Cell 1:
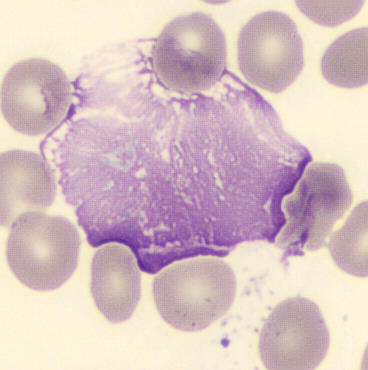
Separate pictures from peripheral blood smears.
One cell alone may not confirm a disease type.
Lysed cell.
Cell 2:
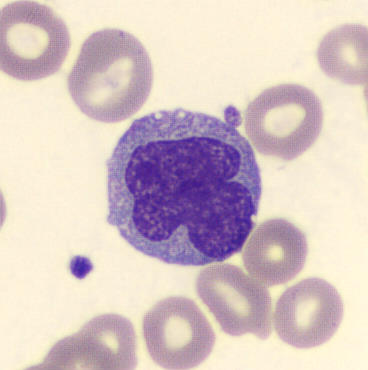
Monocyte.
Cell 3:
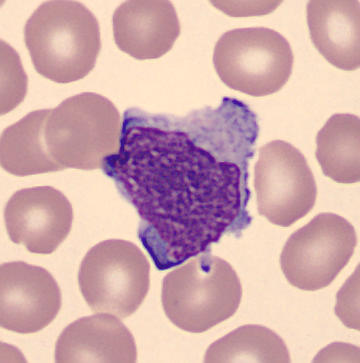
Hyperbasophilic/activated lymphocyte.